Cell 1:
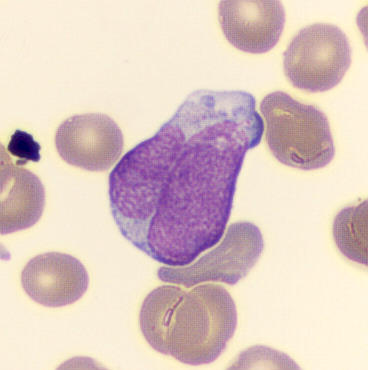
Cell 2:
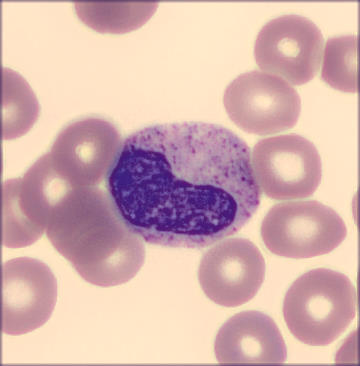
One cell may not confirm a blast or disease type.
Cells from blood smears; they may come from different patients.
Cell 1: acute promyelocytic leukemia (AML-M3) cell
Cell 2: metamyelocyte